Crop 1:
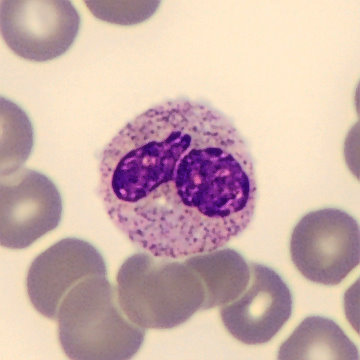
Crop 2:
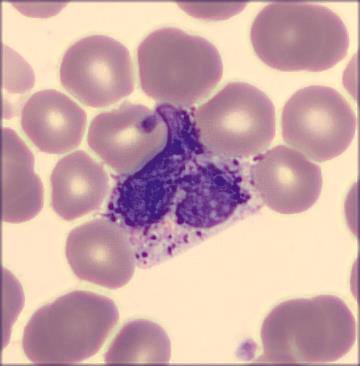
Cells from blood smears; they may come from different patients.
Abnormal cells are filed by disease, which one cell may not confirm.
Crop 1: neutrophil
Crop 2: basophil